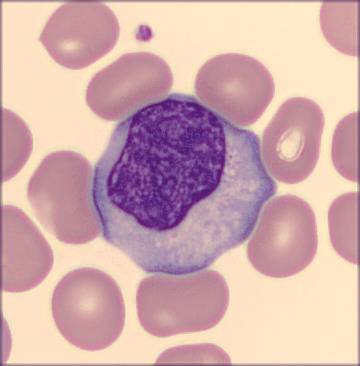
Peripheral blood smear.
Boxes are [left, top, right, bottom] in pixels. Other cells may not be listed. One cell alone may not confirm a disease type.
Hyperbasophilic/activated lymphocyte: [89, 91, 275, 277]